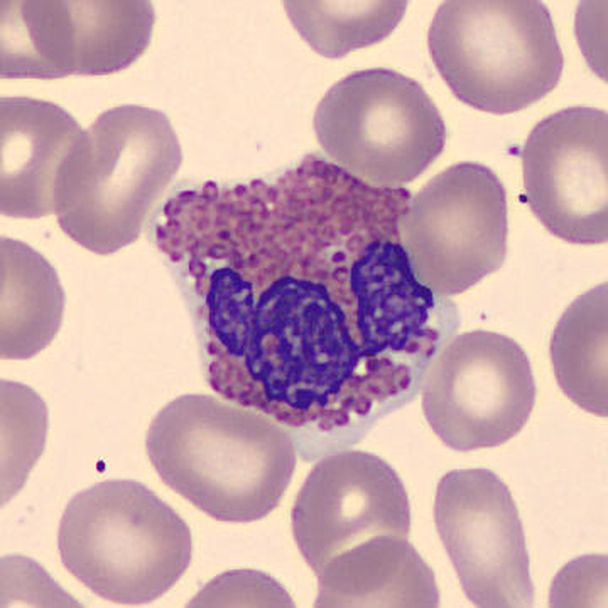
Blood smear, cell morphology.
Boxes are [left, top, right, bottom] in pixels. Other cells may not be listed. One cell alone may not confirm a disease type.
Eosinophil: [155, 148, 441, 461]